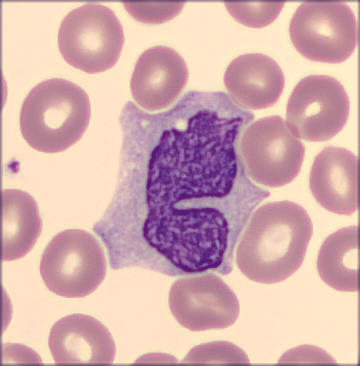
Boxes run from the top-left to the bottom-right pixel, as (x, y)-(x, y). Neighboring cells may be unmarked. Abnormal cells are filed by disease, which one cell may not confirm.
Stained blood film.
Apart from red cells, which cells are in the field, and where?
Monocyte: (95, 90)-(264, 280)